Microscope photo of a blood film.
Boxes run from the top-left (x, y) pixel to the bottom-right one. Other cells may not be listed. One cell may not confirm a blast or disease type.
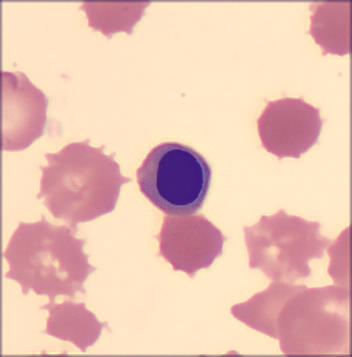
(135, 139) to (214, 216): erythroblast